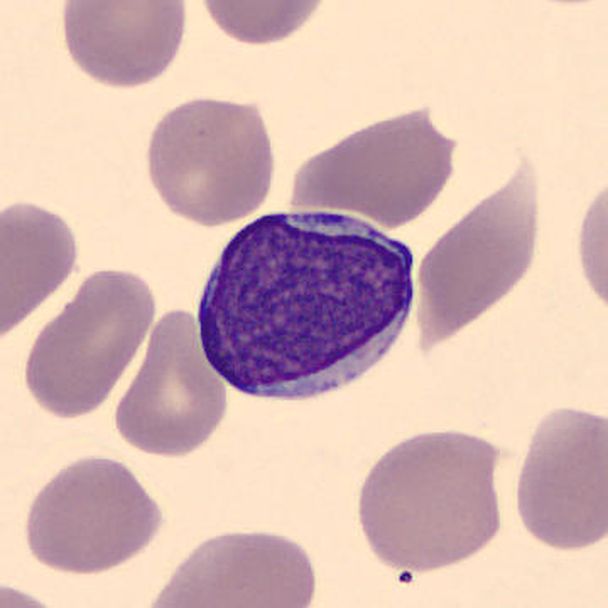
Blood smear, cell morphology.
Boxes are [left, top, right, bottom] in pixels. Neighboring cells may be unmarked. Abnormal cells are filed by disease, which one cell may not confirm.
[197, 206, 417, 402]: marginal zone lymphoma cell